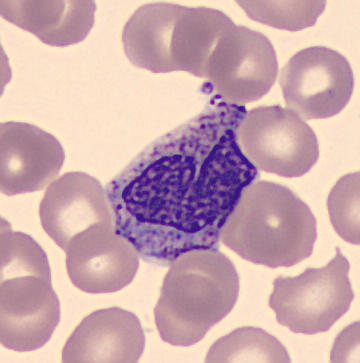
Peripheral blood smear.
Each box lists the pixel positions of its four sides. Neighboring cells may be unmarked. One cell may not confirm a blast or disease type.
Metamyelocyte: left=104, top=103, right=257, bottom=268